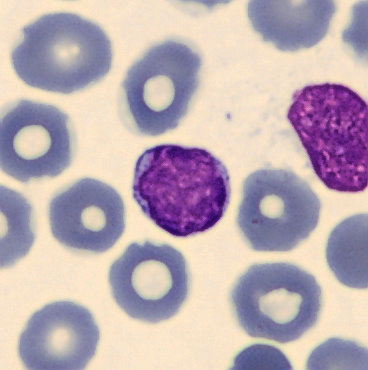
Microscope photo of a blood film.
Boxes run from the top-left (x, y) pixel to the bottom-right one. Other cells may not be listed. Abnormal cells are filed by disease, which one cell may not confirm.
(130, 140) to (231, 240): chronic lymphocytic leukemia cell
(285, 80) to (368, 193): chronic lymphocytic leukemia cell